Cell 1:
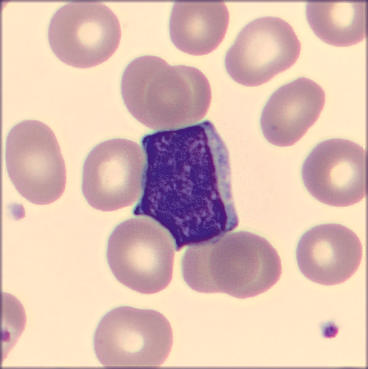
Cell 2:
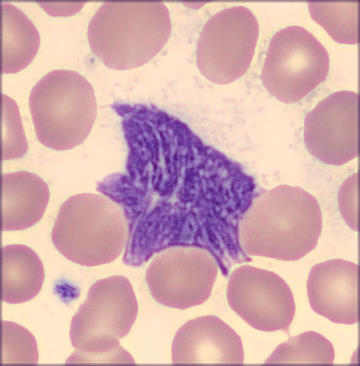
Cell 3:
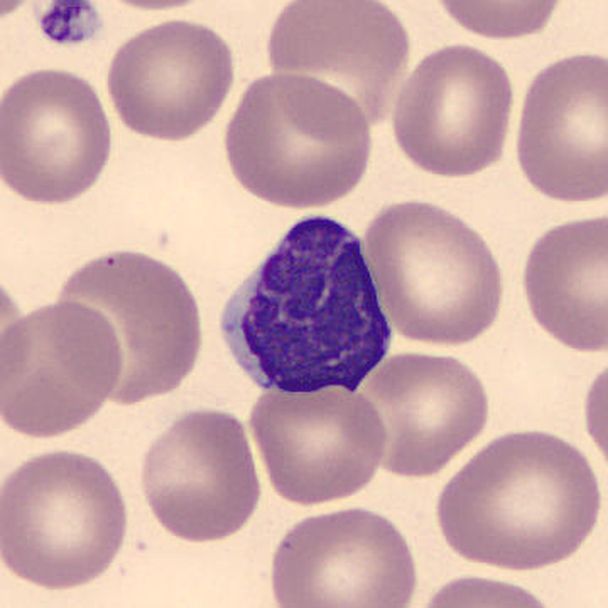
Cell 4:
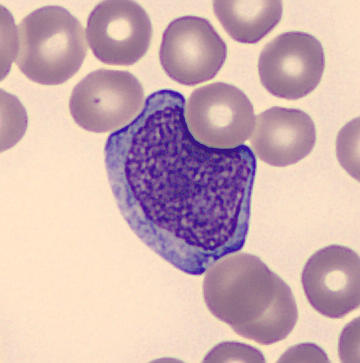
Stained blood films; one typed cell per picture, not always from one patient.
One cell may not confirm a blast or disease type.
Cell 1: chronic lymphocytic leukemia cell
Cell 2: lysed cell
Cell 3: chronic lymphocytic leukemia cell
Cell 4: myeloblast